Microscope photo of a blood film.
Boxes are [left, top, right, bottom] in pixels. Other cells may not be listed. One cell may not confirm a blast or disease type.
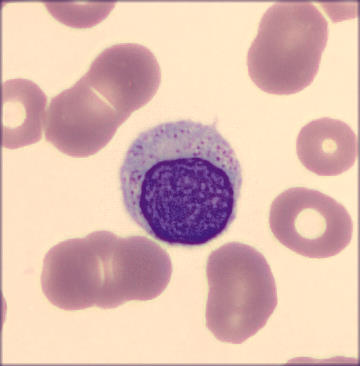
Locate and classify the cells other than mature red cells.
Large granular lymphocyte: [118, 118, 244, 247]